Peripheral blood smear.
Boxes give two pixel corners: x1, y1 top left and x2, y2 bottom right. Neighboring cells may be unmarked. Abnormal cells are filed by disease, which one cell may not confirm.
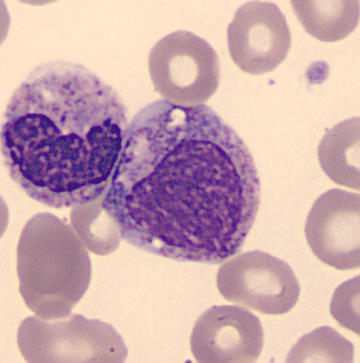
x1=104 y1=99 x2=262 y2=265: myelocyte